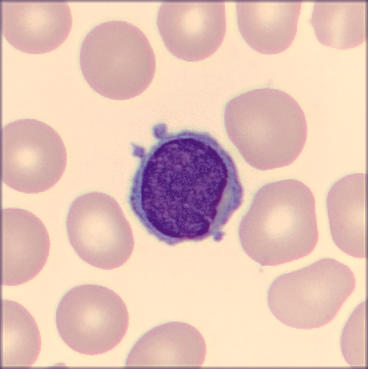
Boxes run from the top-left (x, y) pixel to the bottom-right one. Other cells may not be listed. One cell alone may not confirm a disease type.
Microscope photo of a blood film.
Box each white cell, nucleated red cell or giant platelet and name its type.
Lymphocyte: (128, 125) to (243, 245)